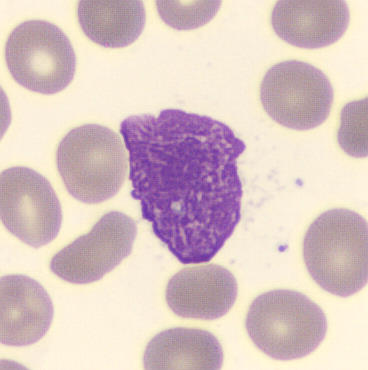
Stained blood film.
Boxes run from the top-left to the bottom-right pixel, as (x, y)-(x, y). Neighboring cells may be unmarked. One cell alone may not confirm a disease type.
(121, 105)-(249, 267): lysed cell